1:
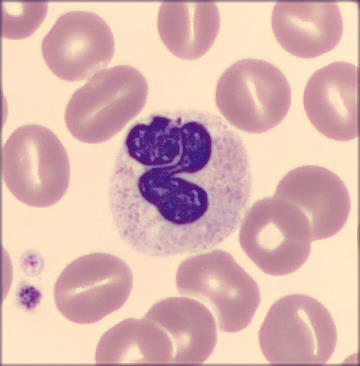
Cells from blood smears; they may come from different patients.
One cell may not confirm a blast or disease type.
Neutrophil.
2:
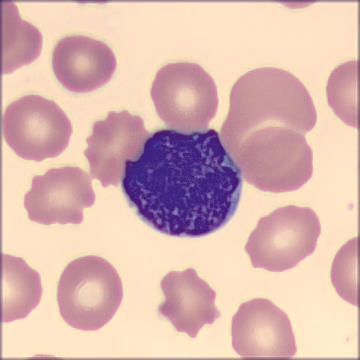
Undifferentiated blast.
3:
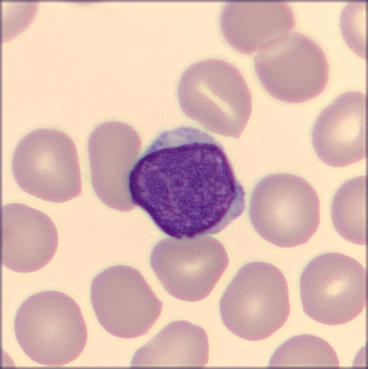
Chronic lymphocytic leukemia cell.
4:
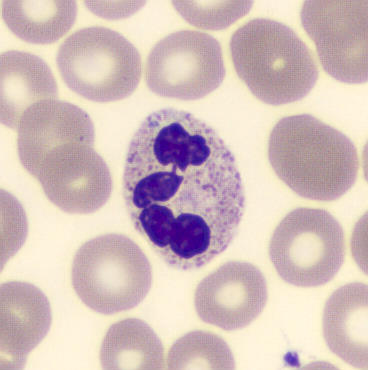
Neutrophil.
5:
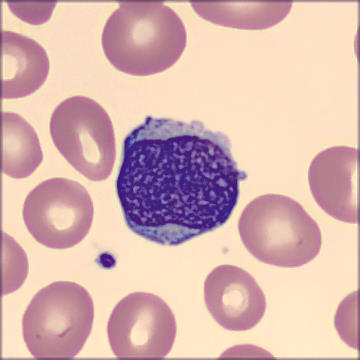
Undifferentiated blast.
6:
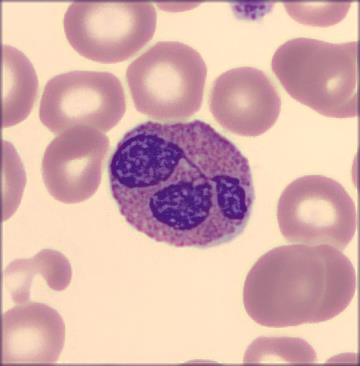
Eosinophil.